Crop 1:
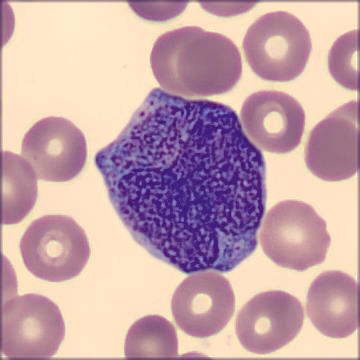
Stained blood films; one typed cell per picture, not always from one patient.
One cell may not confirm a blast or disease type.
Acute promyelocytic leukemia (AML-M3) cell.
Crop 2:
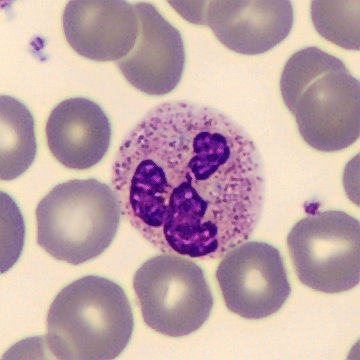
Neutrophil.
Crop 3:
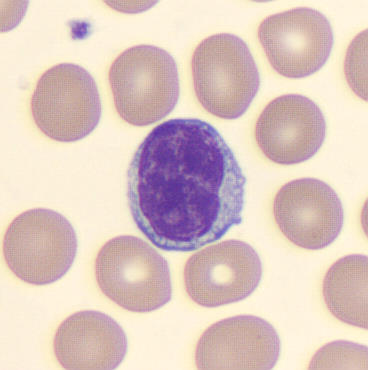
Chronic lymphocytic leukemia cell.
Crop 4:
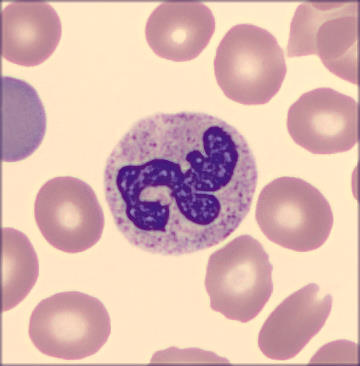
Neutrophil.
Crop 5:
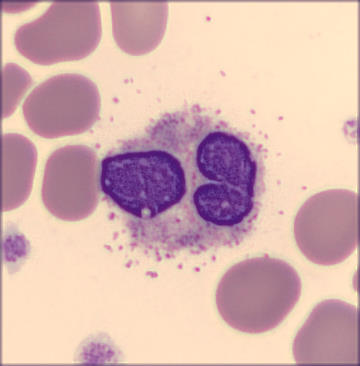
Lysed cell.
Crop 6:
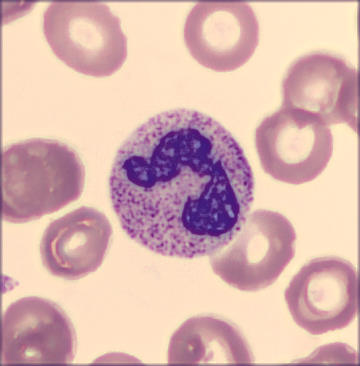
Neutrophil.
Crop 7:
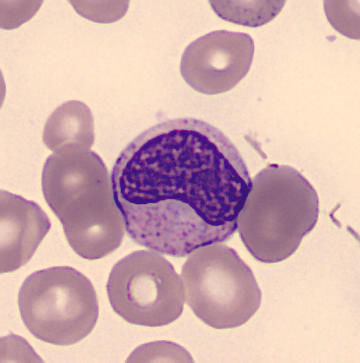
Metamyelocyte.
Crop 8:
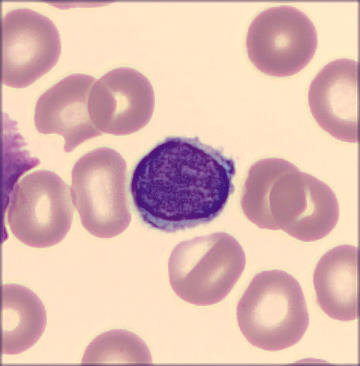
Chronic lymphocytic leukemia cell.